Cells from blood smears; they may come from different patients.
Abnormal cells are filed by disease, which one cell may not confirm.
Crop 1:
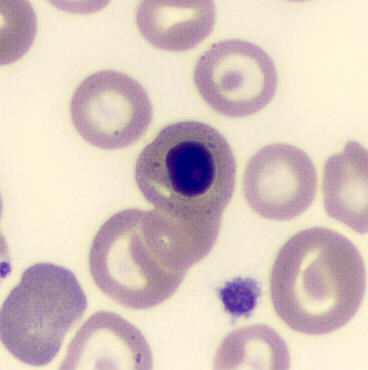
Erythroblast.
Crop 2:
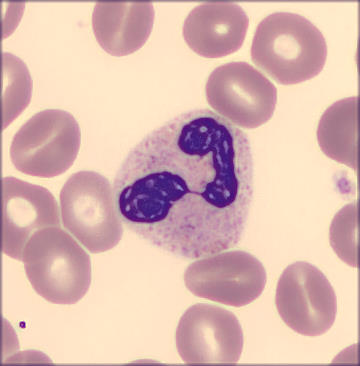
Neutrophil.
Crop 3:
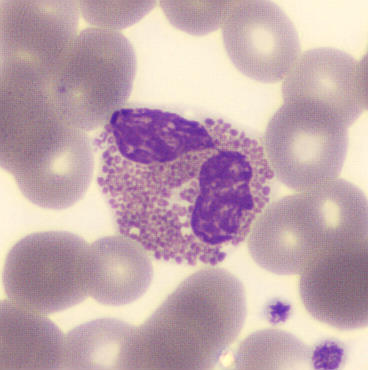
Eosinophil.
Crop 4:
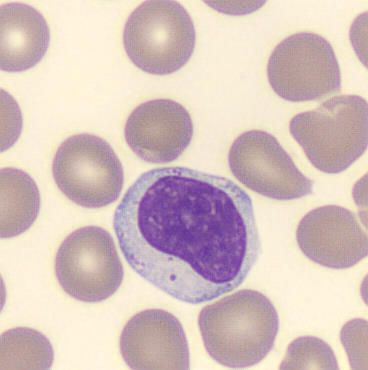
Large granular lymphocyte.